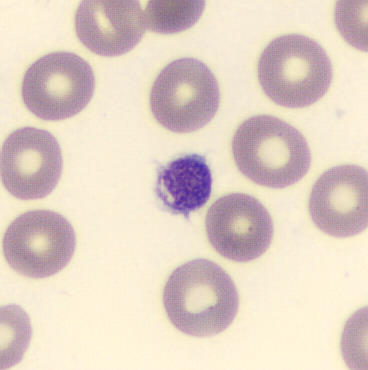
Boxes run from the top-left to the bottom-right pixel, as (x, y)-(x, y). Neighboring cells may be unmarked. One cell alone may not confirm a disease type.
Blood smear, cell morphology.
Giant platelet: (136, 152)-(238, 205)